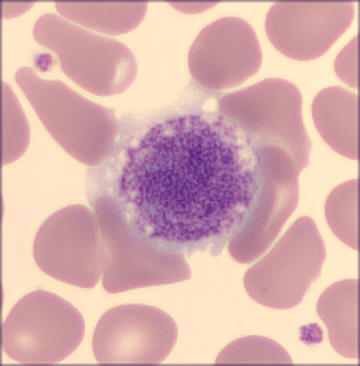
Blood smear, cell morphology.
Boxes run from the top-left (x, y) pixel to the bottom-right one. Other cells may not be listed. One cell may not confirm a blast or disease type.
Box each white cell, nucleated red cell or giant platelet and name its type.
Giant platelet: (119, 109) to (248, 253)